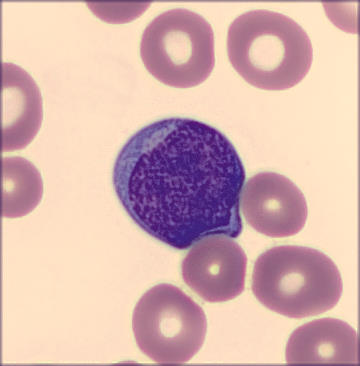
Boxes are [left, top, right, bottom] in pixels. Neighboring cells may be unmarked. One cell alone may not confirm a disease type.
Microscope photo of a blood film.
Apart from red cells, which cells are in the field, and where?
Lymphoblast: [112, 113, 245, 252]